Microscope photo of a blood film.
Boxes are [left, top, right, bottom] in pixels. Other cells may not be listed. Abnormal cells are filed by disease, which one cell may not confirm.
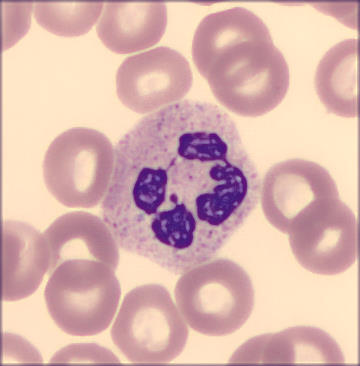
[99, 98, 261, 275]: neutrophil